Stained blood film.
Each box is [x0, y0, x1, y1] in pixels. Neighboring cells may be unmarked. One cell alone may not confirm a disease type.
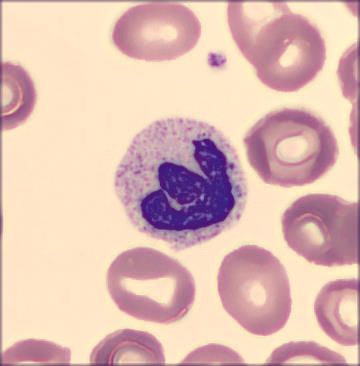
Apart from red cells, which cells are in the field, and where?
Neutrophil: [114, 115, 247, 252]